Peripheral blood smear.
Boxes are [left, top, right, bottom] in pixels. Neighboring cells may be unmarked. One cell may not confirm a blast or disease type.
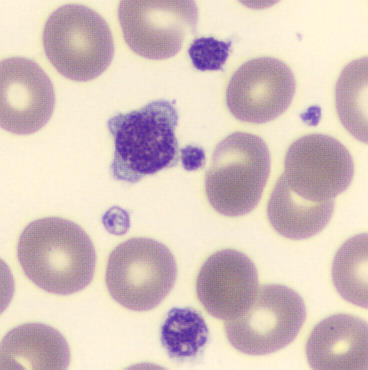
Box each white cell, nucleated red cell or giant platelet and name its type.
Giant platelet: [106, 99, 180, 184]